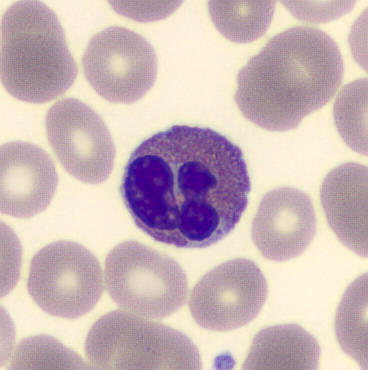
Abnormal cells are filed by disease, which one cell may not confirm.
Stained blood film.
The cell is an eosinophil.